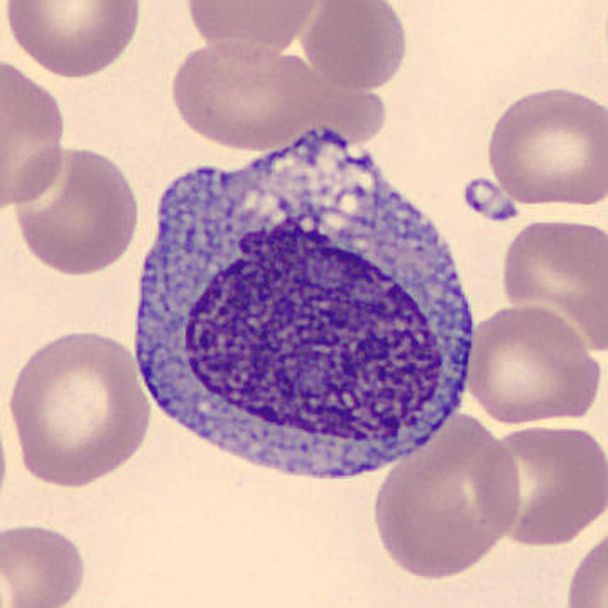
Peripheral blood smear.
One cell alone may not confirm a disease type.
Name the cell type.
Monoblast.